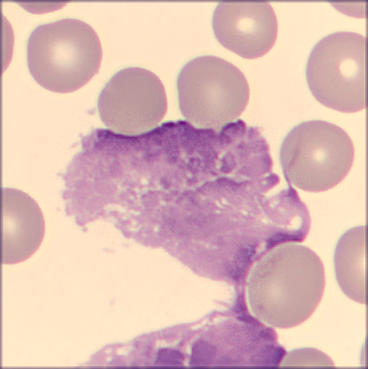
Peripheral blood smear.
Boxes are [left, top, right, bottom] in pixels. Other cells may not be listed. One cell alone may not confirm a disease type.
[61, 116, 310, 285]: lysed cell